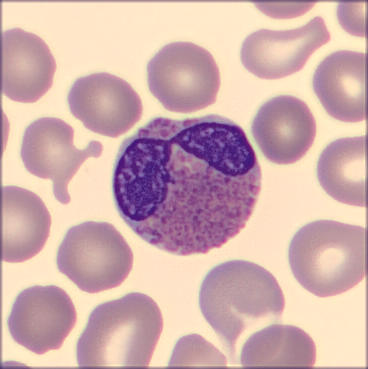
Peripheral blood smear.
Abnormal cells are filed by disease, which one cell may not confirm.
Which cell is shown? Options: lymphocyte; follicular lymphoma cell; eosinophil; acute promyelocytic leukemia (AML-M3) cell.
Eosinophil.